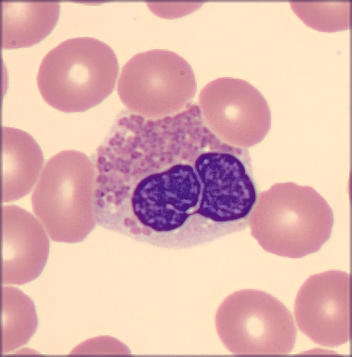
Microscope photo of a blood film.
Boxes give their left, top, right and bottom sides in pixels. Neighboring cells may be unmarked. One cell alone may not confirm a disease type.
Eosinophil: left=92, top=99, right=257, bottom=251